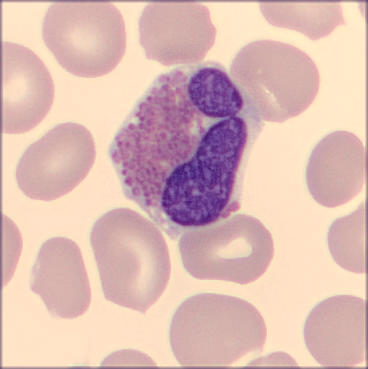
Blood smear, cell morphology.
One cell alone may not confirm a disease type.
Eosinophil.